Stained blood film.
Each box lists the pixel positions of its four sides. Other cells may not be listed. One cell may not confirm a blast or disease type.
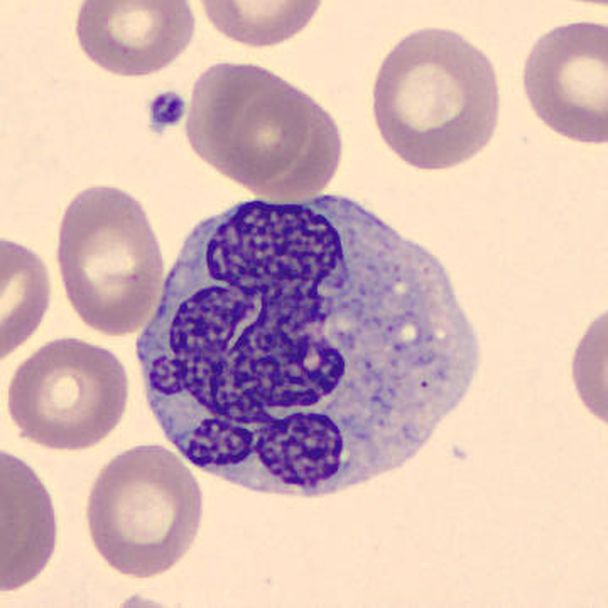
left=134, top=189, right=475, bottom=502: monocyte